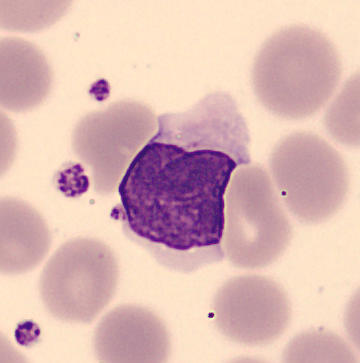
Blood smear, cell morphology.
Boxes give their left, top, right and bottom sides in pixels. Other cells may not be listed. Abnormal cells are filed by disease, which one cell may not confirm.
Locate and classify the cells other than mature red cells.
Sézary cell: left=117, top=97, right=252, bottom=273